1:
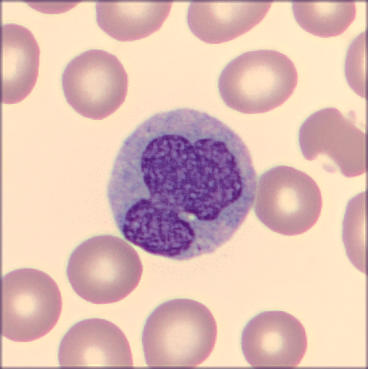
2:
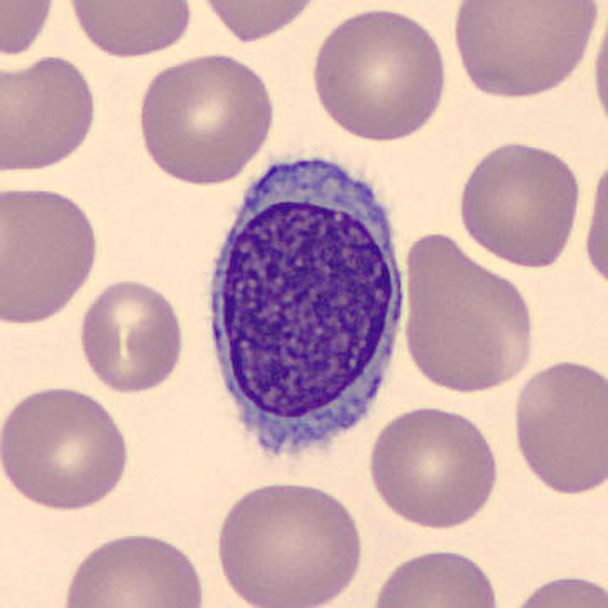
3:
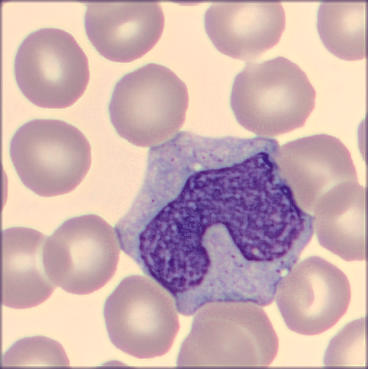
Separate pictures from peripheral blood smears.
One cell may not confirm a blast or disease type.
1: monocyte
2: marginal zone lymphoma cell
3: monocyte